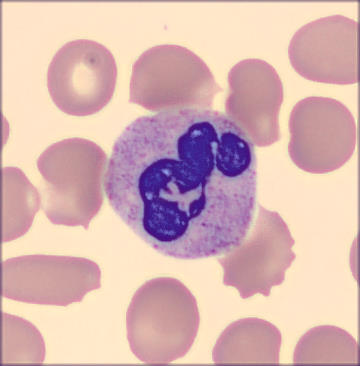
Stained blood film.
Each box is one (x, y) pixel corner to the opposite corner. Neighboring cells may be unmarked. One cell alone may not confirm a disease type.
Neutrophil: (104, 106) to (259, 261)